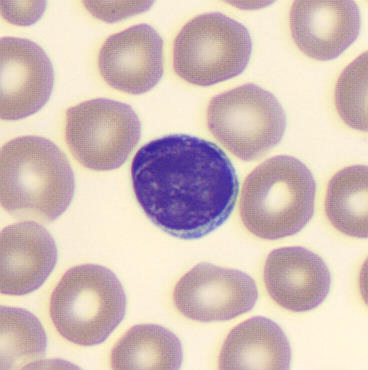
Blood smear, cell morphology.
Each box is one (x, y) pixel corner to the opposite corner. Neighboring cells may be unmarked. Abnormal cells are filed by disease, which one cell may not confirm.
Chronic lymphocytic leukemia cell: (128, 132) to (240, 241)